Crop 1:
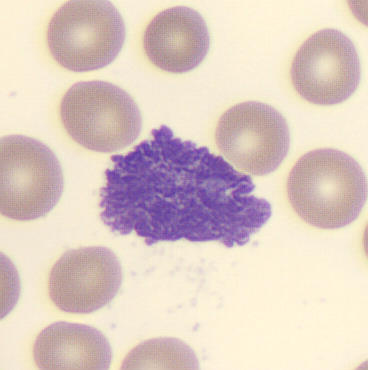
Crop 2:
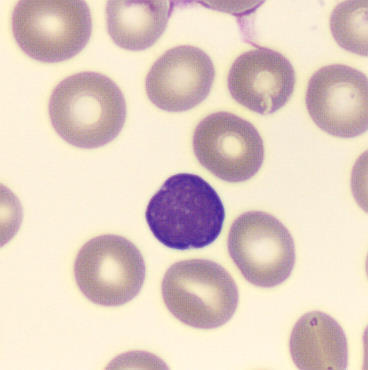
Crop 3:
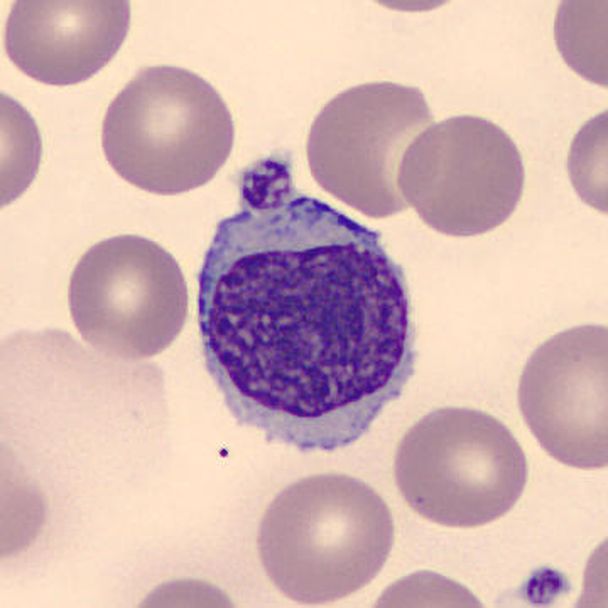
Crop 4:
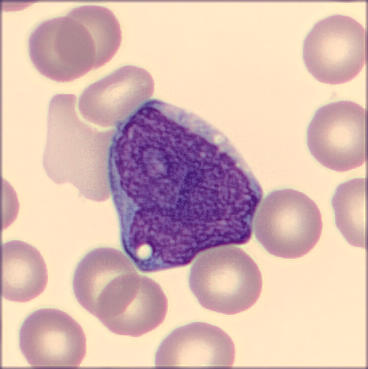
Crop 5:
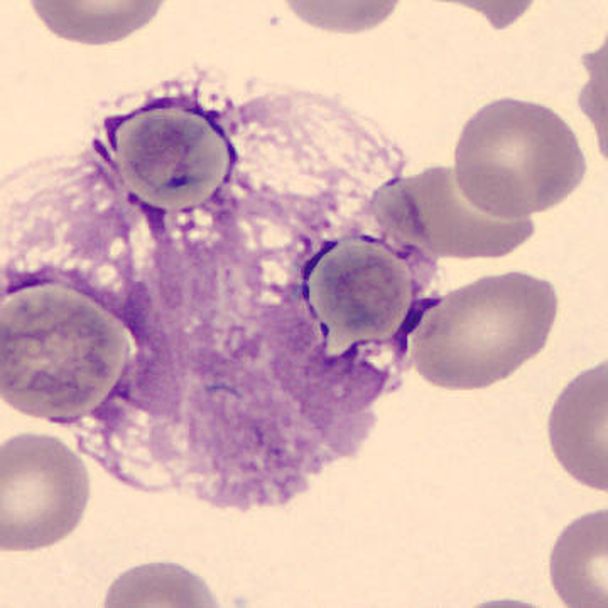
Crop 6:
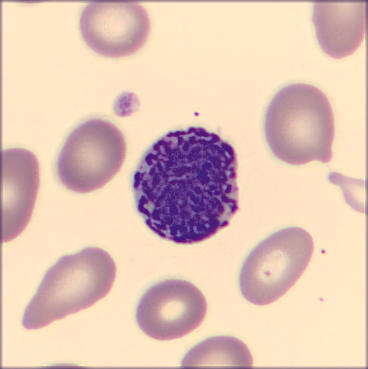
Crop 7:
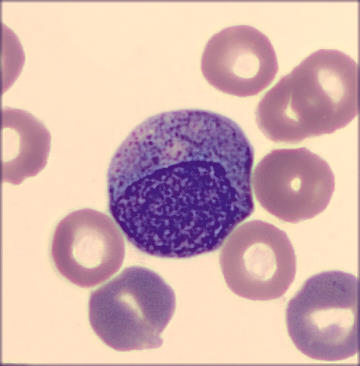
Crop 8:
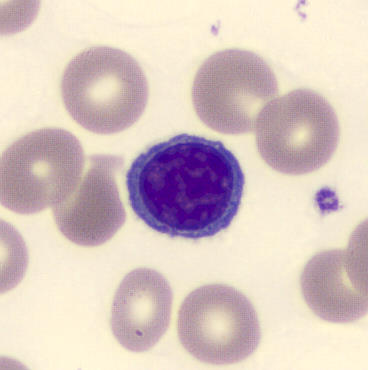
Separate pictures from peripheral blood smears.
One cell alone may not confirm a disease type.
Crop 1: lysed cell
Crop 2: follicular lymphoma cell
Crop 3: marginal zone lymphoma cell
Crop 4: lymphoblast
Crop 5: lysed cell
Crop 6: basophil
Crop 7: myelocyte
Crop 8: lymphocyte